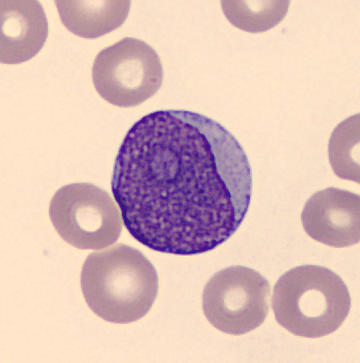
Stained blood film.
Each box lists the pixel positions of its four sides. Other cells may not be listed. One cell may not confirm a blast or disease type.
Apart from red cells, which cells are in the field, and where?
Myeloblast: left=109, top=108, right=254, bottom=257